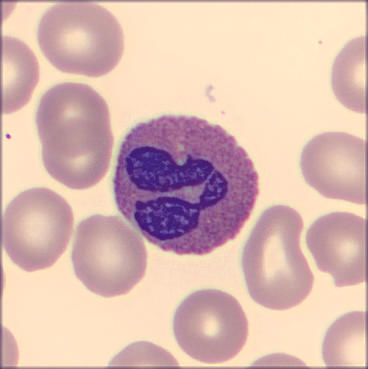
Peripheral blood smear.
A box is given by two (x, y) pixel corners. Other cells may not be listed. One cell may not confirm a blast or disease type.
Eosinophil: (111, 113)-(260, 259)